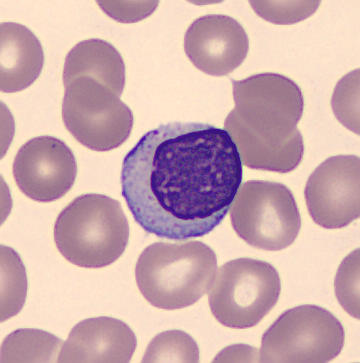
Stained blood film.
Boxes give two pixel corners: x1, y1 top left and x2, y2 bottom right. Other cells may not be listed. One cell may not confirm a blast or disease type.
Large granular lymphocyte: x1=118 y1=119 x2=243 y2=240